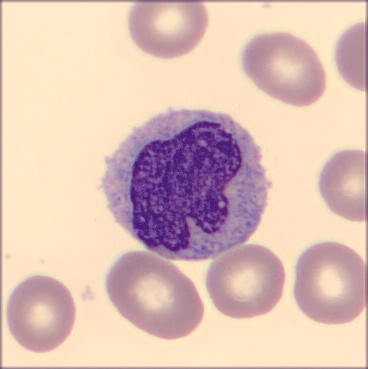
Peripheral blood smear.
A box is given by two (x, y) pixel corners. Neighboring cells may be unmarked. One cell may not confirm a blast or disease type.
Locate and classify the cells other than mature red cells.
Monocyte: (101, 105)-(270, 261)